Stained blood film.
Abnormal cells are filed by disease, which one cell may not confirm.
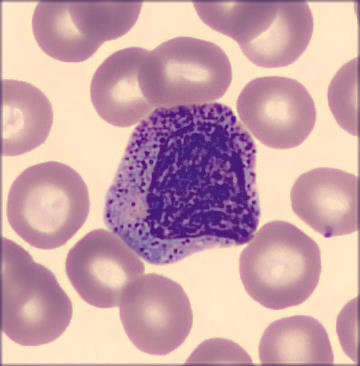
Myelocyte.